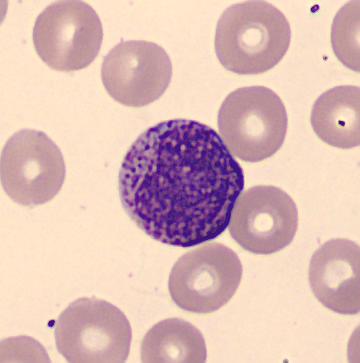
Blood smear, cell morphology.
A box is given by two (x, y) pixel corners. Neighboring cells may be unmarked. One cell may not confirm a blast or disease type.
Myelocyte: (117, 116)-(246, 249)